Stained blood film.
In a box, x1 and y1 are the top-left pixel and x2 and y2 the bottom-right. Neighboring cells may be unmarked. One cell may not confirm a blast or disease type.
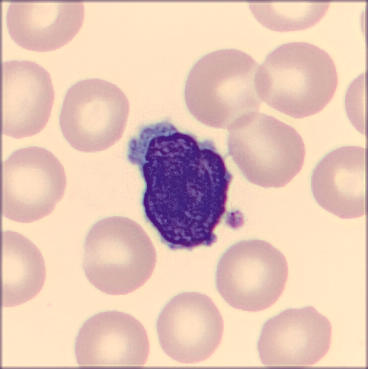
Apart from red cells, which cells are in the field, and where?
Sézary cell: x1=128 y1=119 x2=231 y2=250